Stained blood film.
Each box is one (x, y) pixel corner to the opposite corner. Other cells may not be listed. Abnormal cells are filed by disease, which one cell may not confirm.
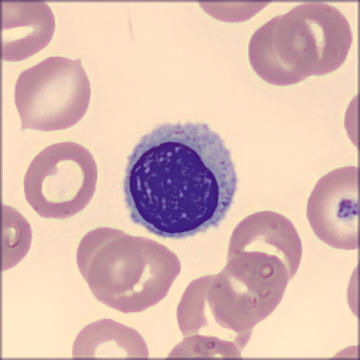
(123, 120) to (238, 239): large granular lymphocyte